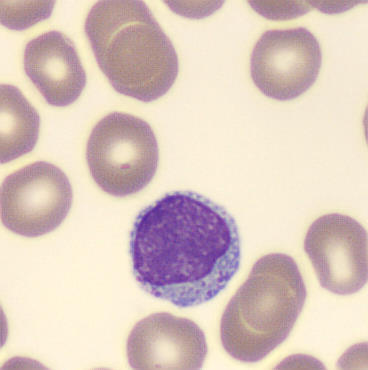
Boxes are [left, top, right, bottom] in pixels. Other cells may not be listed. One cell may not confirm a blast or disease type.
Microscope photo of a blood film.
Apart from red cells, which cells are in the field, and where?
Large granular lymphocyte: [127, 187, 244, 308]